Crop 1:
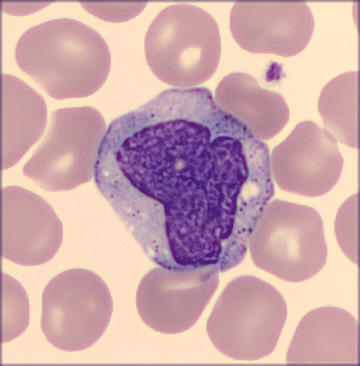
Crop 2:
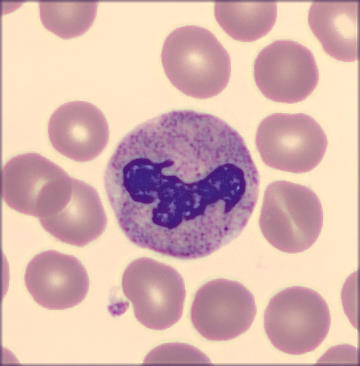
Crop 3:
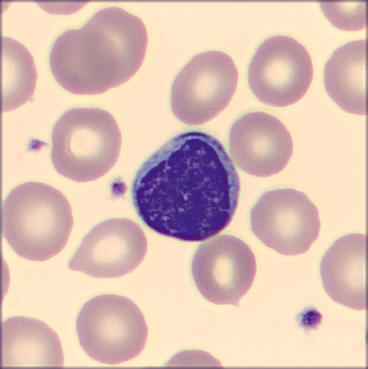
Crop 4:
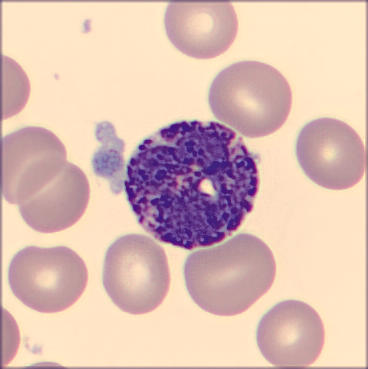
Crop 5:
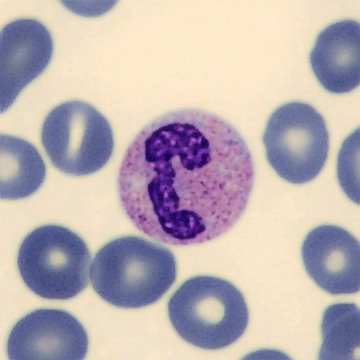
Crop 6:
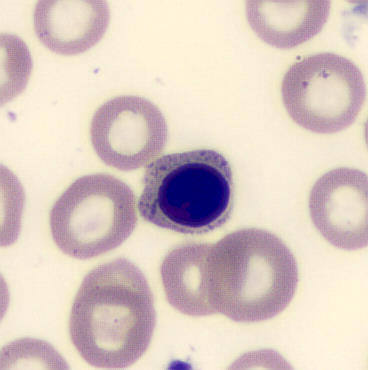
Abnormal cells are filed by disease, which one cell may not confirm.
Separate pictures from peripheral blood smears.
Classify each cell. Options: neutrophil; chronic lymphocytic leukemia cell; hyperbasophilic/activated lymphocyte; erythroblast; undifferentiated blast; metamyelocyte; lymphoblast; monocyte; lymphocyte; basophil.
Crop 1: monocyte
Crop 2: neutrophil
Crop 3: chronic lymphocytic leukemia cell
Crop 4: basophil
Crop 5: neutrophil
Crop 6: erythroblast